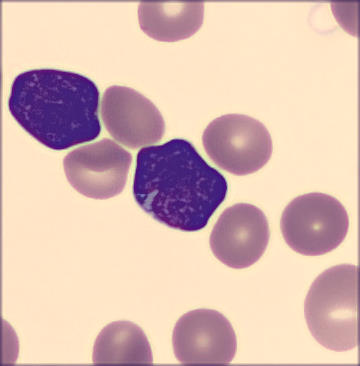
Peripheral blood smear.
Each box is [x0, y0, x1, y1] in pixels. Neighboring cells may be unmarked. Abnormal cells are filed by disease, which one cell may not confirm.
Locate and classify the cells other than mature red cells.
Follicular lymphoma cell: [6, 67, 103, 149]
Follicular lymphoma cell: [131, 136, 226, 231]